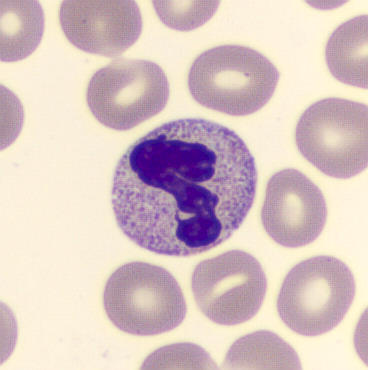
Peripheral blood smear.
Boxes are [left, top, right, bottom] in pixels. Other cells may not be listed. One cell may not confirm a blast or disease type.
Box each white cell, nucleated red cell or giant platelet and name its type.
Neutrophil: [108, 116, 261, 261]